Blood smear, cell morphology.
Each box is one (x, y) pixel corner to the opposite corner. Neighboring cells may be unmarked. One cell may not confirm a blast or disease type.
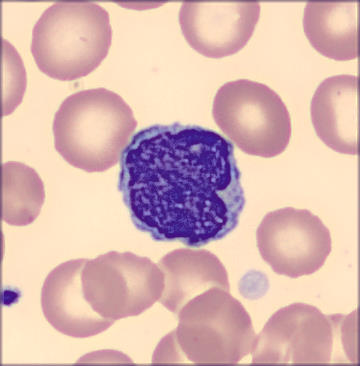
Follicular lymphoma cell: (117, 120) to (247, 247)